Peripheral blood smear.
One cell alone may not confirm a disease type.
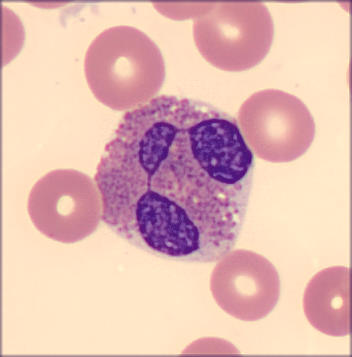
This is an eosinophil.